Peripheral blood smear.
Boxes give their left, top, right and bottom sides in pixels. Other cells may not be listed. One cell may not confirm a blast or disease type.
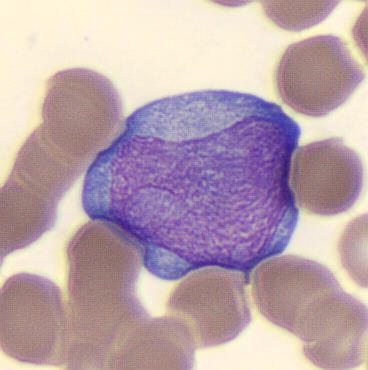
Monoblast: left=83, top=83, right=300, bottom=284